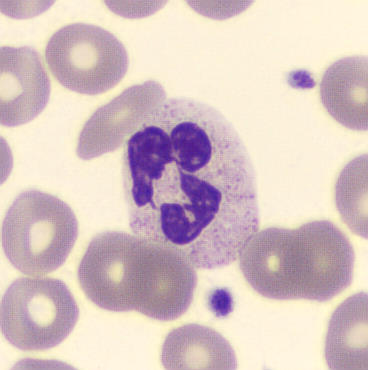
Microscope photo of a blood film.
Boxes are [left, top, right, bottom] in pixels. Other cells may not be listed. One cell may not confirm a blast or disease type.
Neutrophil: [121, 97, 261, 270]